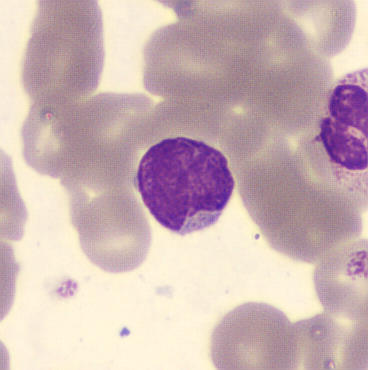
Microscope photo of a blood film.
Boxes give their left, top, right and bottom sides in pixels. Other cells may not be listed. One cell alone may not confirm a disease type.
left=134, top=127, right=236, bottom=236: Sézary cell